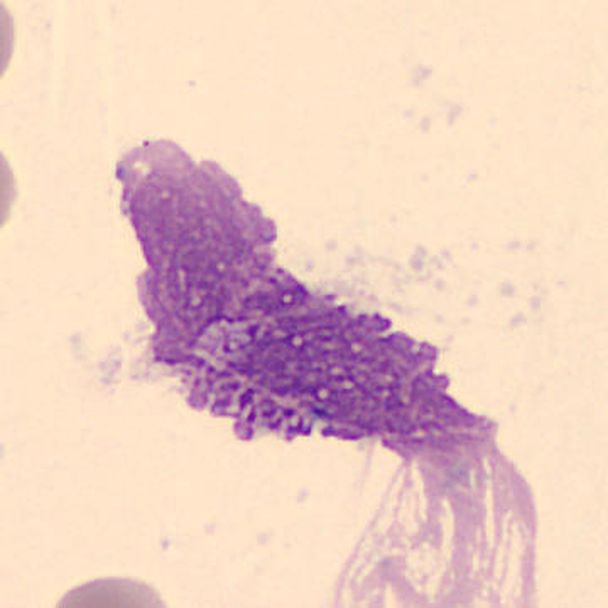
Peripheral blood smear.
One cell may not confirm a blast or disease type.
Cell type: lysed cell.